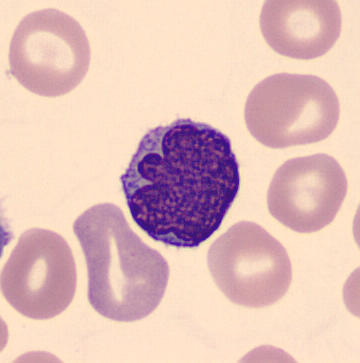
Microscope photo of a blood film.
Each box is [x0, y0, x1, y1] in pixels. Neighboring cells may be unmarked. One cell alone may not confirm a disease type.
Marginal zone lymphoma cell: [119, 117, 241, 248]